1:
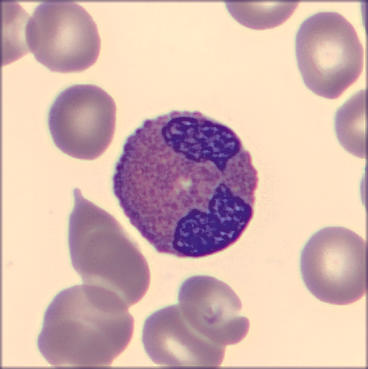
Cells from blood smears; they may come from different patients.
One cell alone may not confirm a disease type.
Eosinophil.
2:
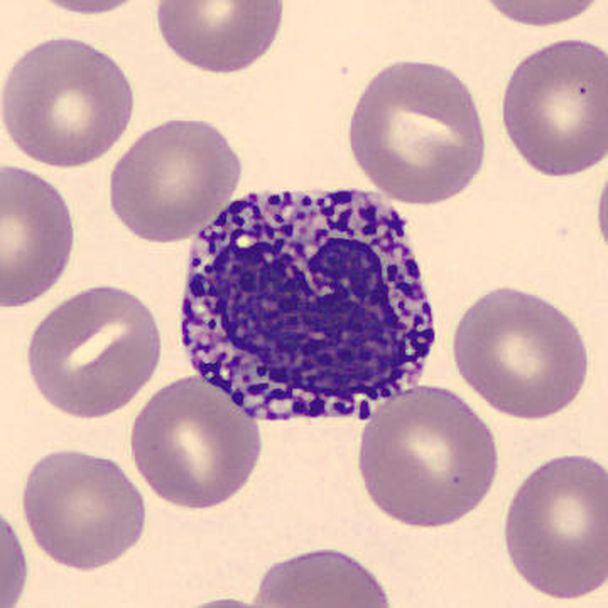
Basophil.
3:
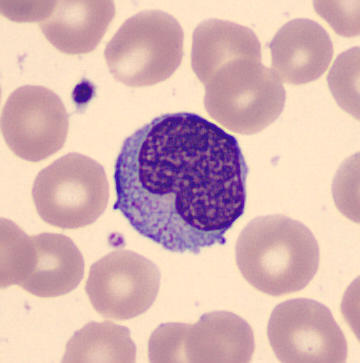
Hyperbasophilic/activated lymphocyte.